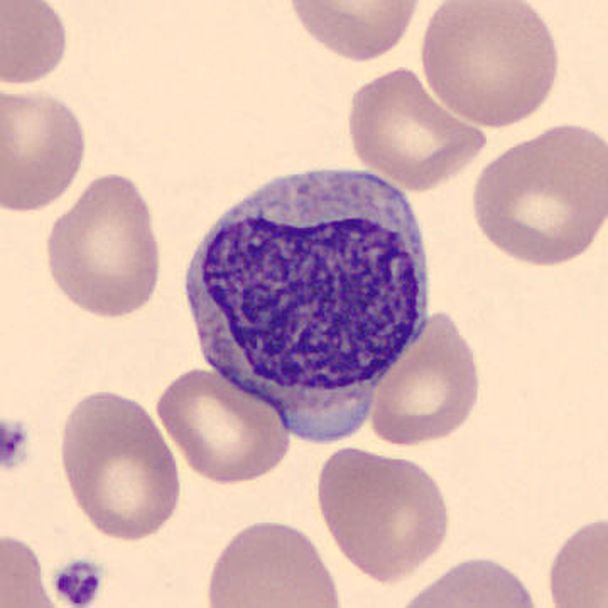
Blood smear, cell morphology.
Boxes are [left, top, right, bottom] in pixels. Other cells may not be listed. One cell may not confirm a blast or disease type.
Myelocyte: [139, 141, 451, 449]